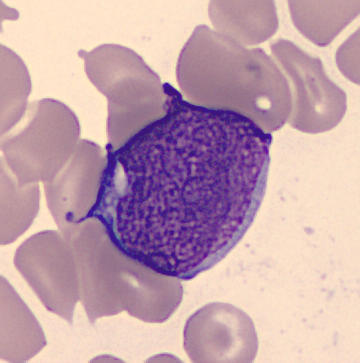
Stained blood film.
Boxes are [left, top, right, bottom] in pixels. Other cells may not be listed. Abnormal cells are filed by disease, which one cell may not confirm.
Myeloblast: [101, 91, 271, 282]